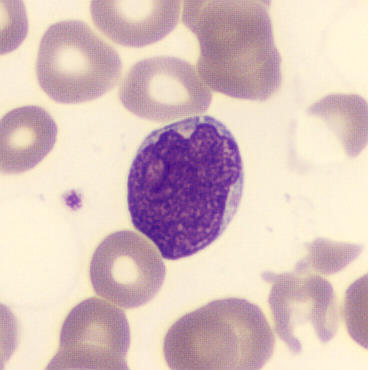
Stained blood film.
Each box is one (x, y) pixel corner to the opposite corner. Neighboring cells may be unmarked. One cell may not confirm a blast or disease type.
Undifferentiated blast: (125, 114) to (247, 262)